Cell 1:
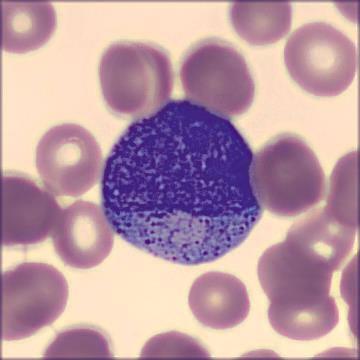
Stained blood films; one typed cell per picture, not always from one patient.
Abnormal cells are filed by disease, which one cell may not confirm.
Promyelocyte.
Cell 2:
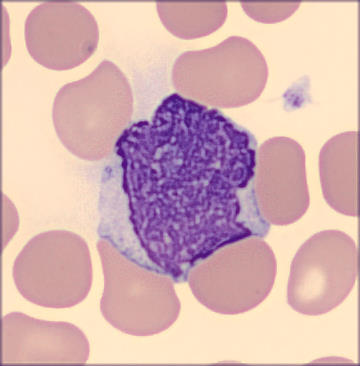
Lysed cell.
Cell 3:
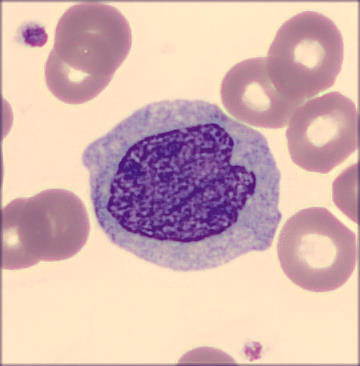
Monocyte.
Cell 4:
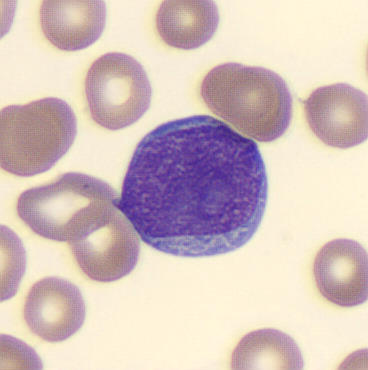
Myeloblast.